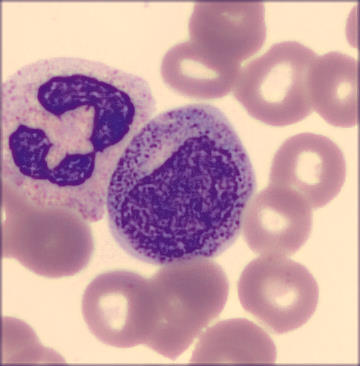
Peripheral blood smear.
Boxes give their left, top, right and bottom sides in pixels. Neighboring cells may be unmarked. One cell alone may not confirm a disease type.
left=3, top=50, right=133, bottom=206: neutrophil
left=103, top=105, right=255, bottom=266: myelocyte